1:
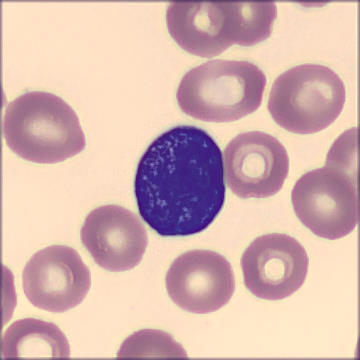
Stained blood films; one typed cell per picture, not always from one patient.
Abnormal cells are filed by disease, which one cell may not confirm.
Undifferentiated blast.
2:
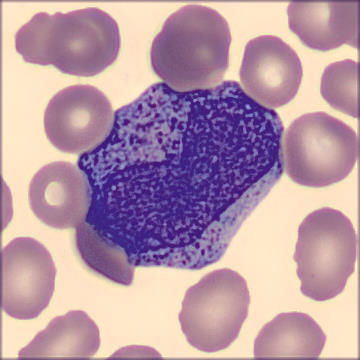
Acute promyelocytic leukemia (AML-M3) cell.